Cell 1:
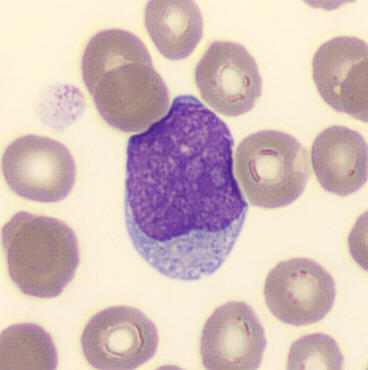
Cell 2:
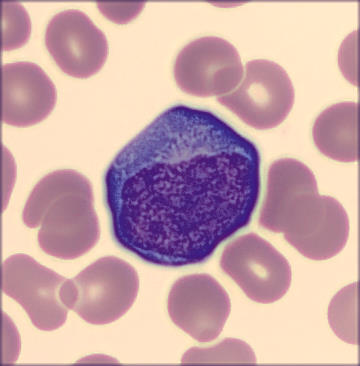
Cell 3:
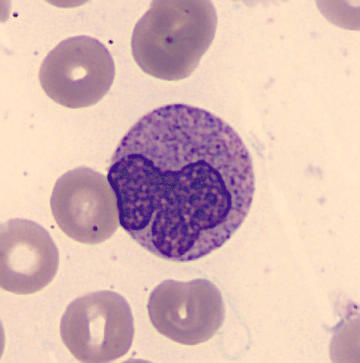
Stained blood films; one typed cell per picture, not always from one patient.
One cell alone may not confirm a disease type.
Cell 1: myeloblast
Cell 2: hyperbasophilic/activated lymphocyte
Cell 3: metamyelocyte